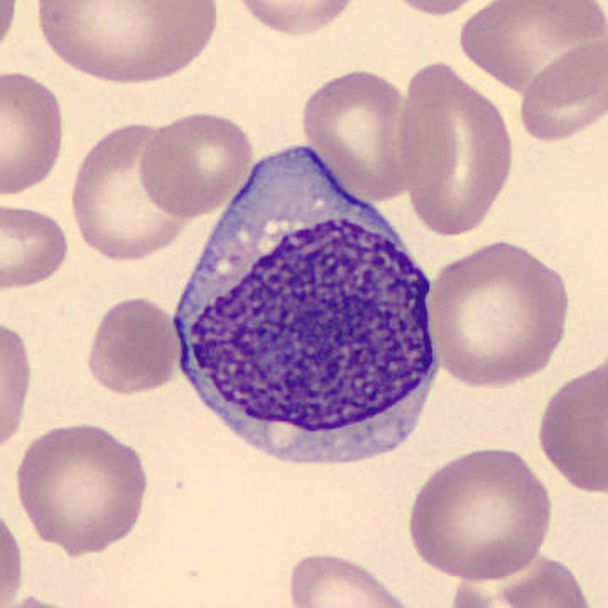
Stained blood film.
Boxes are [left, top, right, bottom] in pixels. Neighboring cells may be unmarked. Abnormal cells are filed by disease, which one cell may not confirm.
Myeloblast: [173, 144, 439, 471]